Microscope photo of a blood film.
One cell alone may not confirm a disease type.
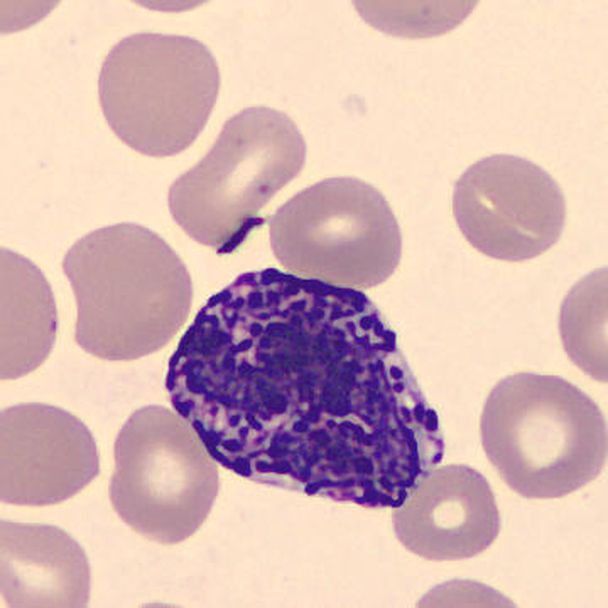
The cell is a basophil.